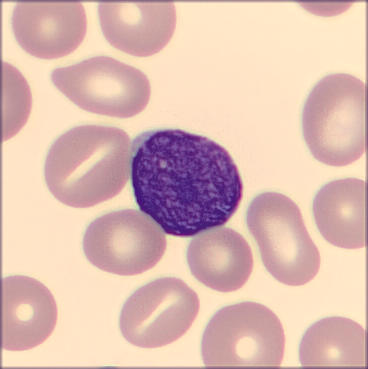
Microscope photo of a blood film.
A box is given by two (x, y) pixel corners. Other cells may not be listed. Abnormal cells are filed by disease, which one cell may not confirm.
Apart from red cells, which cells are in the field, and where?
Lymphoblast: (129, 125)-(243, 238)